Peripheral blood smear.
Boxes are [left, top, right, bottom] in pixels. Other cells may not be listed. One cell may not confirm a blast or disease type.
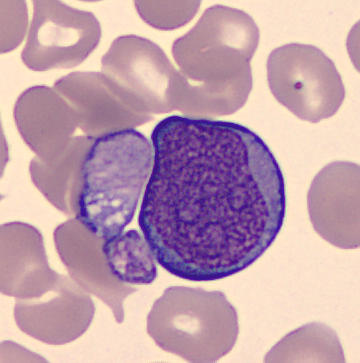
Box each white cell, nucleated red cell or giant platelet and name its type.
Myeloblast: [136, 116, 288, 283]